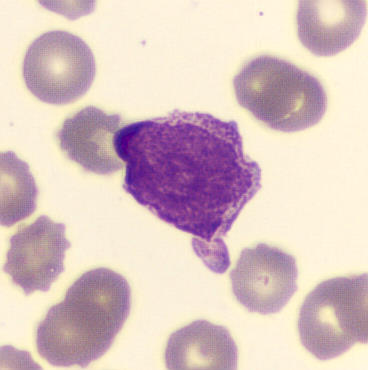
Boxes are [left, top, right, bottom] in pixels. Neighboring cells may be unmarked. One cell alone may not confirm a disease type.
Microscope photo of a blood film.
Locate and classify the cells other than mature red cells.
Acute promyelocytic leukemia (AML-M3) cell: [116, 106, 261, 267]